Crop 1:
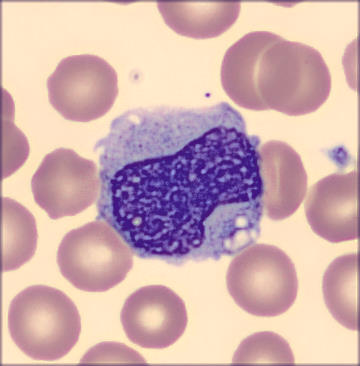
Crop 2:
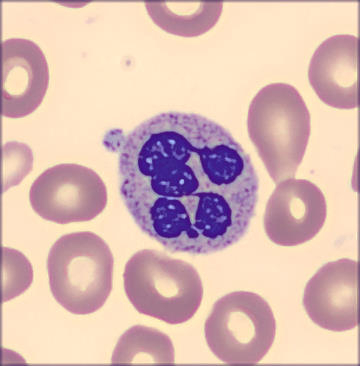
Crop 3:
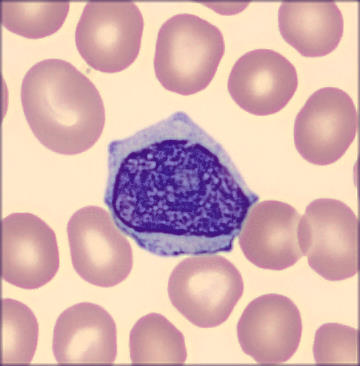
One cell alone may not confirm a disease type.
Stained blood films; one typed cell per picture, not always from one patient.
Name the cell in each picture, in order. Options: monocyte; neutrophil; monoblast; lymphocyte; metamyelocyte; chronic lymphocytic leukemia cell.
Crop 1: monocyte
Crop 2: neutrophil
Crop 3: chronic lymphocytic leukemia cell